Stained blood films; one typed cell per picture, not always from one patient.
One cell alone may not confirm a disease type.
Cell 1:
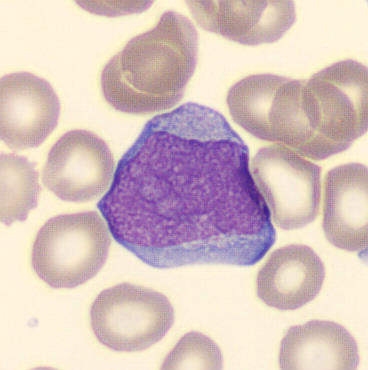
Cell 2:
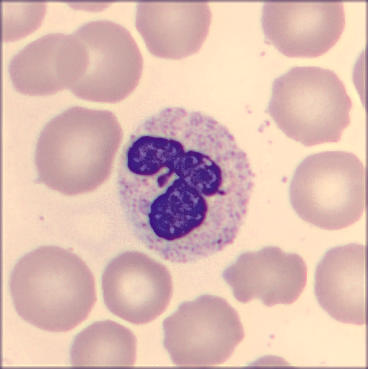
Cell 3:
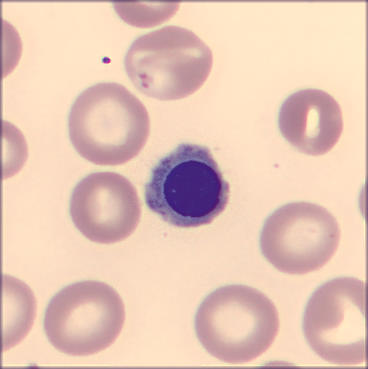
Cell 1: myeloblast
Cell 2: neutrophil
Cell 3: erythroblast